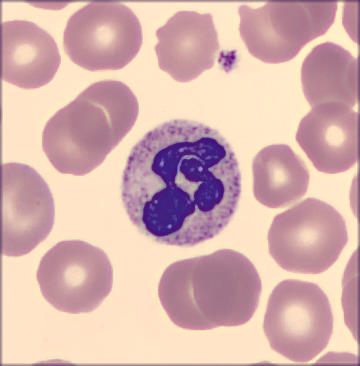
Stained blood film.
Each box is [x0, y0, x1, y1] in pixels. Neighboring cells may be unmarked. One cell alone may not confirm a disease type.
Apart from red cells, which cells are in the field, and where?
Neutrophil: [120, 117, 243, 248]